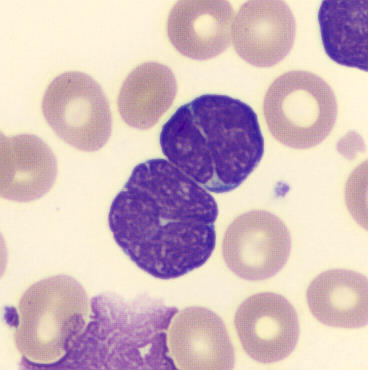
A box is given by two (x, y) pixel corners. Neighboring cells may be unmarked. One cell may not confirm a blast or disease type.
Blood smear, cell morphology.
(52, 308)-(226, 370): lysed cell
(107, 157)-(219, 281): mantle cell lymphoma cell
(160, 90)-(264, 194): mantle cell lymphoma cell
3 cells are marked: mantle cell lymphoma cell (2) and lysed cell (1).